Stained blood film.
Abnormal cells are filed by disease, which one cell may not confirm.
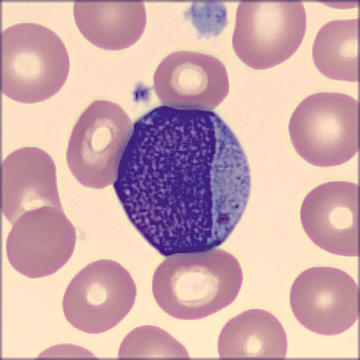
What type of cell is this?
The cell is a myeloblast.